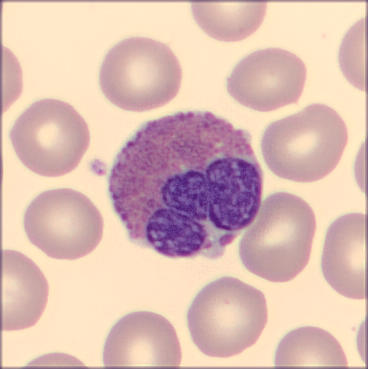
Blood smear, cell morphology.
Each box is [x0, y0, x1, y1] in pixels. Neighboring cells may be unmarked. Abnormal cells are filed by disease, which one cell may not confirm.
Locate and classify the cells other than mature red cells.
Eosinophil: [107, 107, 263, 259]